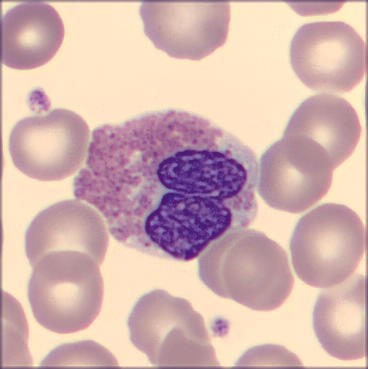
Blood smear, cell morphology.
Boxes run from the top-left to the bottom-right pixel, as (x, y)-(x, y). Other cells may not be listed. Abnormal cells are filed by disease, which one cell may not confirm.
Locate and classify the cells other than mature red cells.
Eosinophil: (75, 107)-(259, 264)